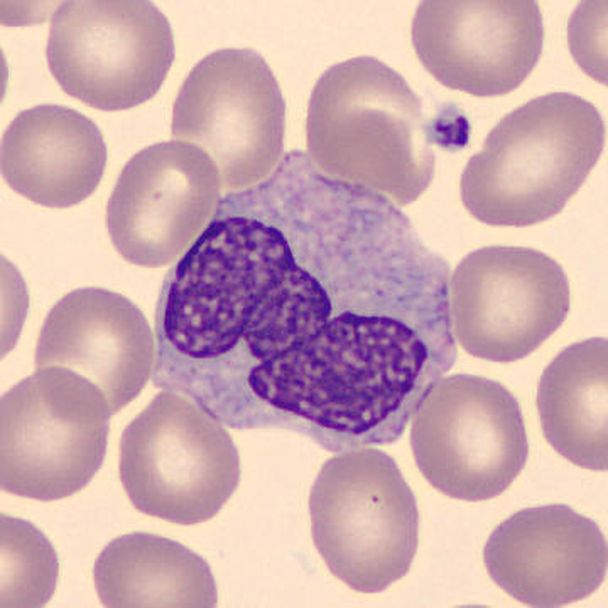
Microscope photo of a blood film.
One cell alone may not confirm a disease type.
Monocyte.